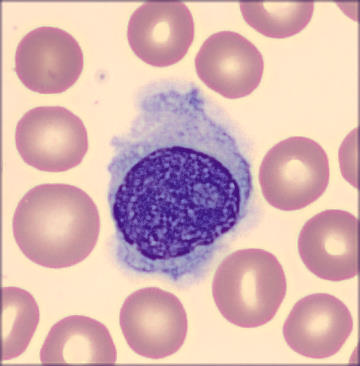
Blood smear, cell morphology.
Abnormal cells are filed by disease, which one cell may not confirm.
Marginal zone lymphoma cell.